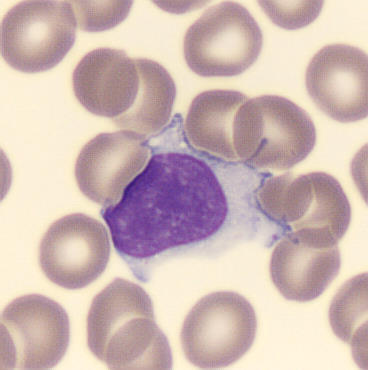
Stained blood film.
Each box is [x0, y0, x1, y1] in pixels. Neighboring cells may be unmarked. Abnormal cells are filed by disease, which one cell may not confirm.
[102, 89, 273, 247]: hyperbasophilic/activated lymphocyte